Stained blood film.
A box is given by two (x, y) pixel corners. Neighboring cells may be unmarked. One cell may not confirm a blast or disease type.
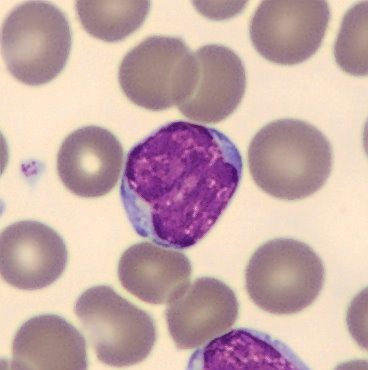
(117, 118)-(244, 250): follicular lymphoma cell